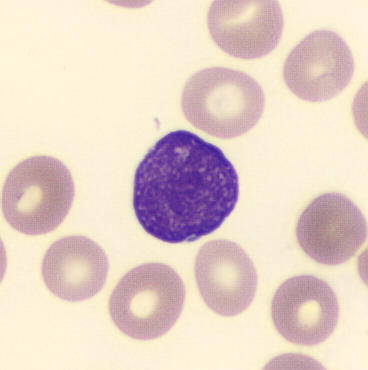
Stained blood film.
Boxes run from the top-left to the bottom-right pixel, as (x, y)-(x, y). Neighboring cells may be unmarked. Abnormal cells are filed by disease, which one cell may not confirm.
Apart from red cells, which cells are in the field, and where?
Mantle cell lymphoma cell: (129, 128)-(241, 245)